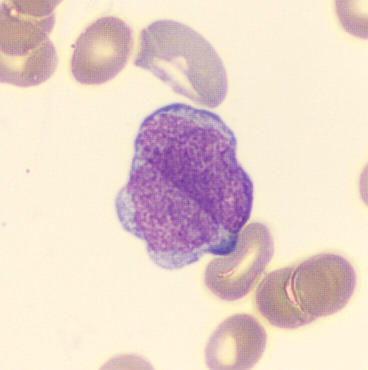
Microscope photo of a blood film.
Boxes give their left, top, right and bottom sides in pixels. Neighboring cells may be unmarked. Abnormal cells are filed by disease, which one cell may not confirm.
left=112, top=102, right=258, bottom=271: acute promyelocytic leukemia (AML-M3) cell